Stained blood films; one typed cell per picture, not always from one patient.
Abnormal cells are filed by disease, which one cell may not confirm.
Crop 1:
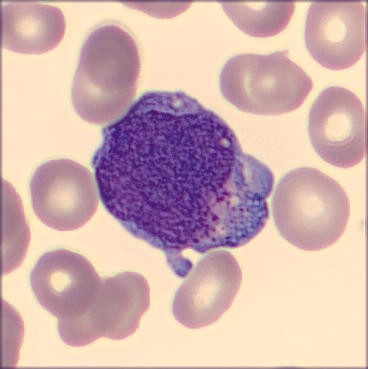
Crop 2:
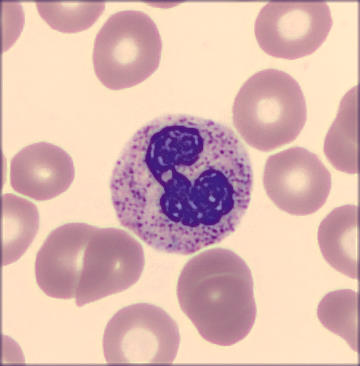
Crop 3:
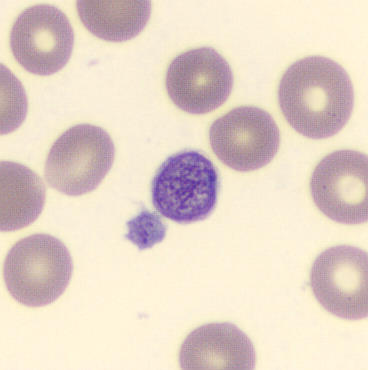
Crop 1: acute promyelocytic leukemia (AML-M3) cell
Crop 2: neutrophil
Crop 3: giant platelet